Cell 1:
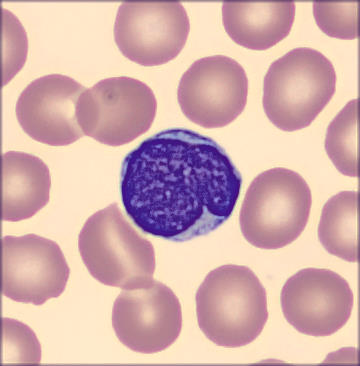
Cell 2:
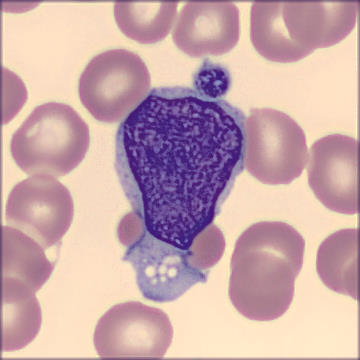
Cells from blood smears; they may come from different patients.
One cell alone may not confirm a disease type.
Cell 1: follicular lymphoma cell
Cell 2: myeloblast